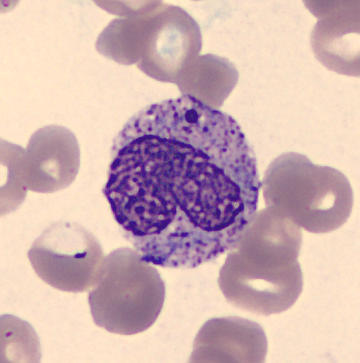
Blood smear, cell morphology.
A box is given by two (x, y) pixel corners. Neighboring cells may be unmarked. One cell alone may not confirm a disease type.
Metamyelocyte: (100, 95)-(260, 271)